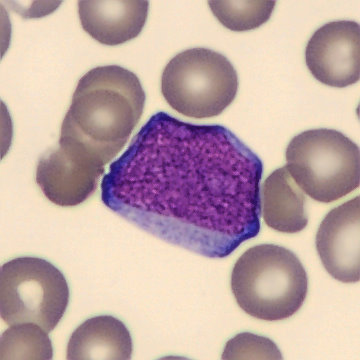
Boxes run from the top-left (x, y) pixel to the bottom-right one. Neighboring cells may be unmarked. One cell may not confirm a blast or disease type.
Microscope photo of a blood film.
Undifferentiated blast: (98, 110) to (267, 260)